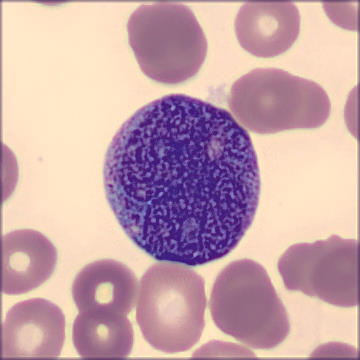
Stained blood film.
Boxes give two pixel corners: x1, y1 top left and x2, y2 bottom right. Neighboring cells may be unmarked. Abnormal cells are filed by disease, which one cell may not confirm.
x1=102 y1=95 x2=261 y2=268: acute promyelocytic leukemia (AML-M3) cell